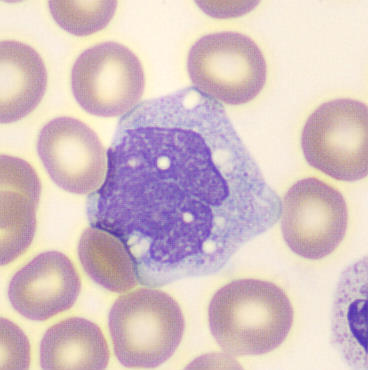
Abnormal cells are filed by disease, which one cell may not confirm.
Peripheral blood smear.
Monocyte.